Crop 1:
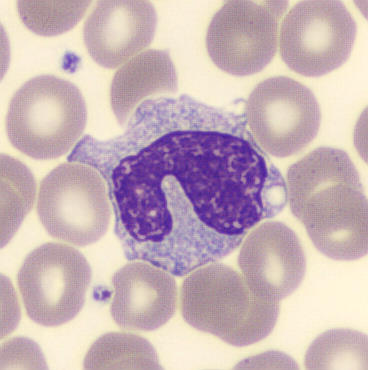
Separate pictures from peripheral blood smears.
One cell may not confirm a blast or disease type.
Monocyte.
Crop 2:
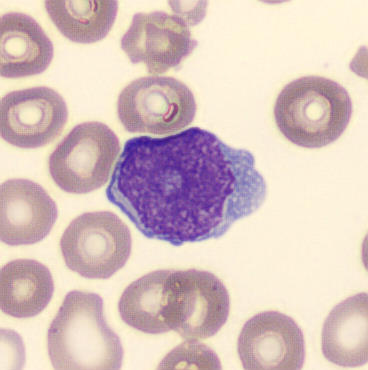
Undifferentiated blast.
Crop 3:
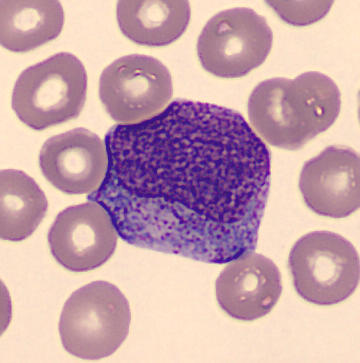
Promyelocyte.
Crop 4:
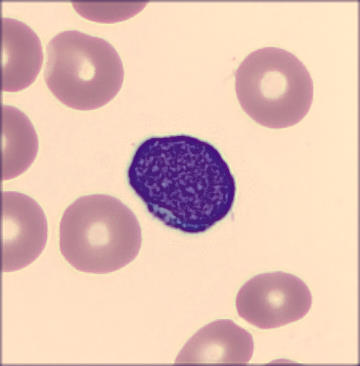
Lymphoblast.
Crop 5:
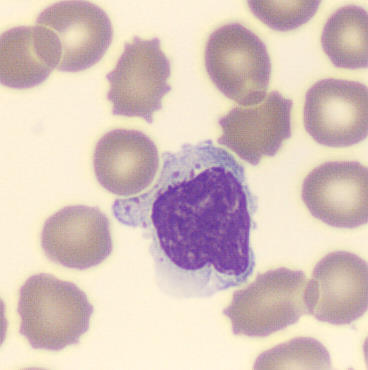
Large granular lymphocyte.
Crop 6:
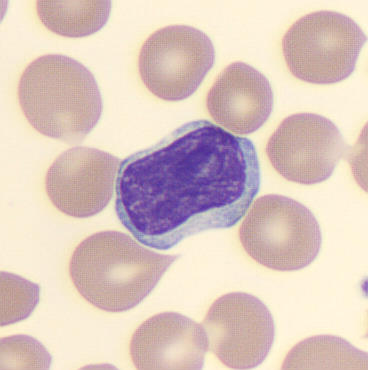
Chronic lymphocytic leukemia cell.